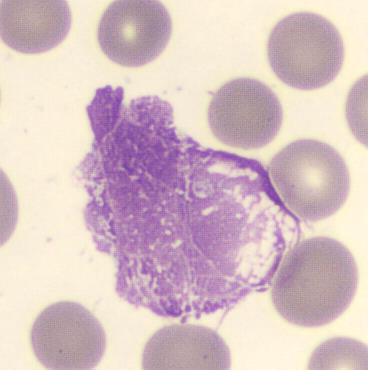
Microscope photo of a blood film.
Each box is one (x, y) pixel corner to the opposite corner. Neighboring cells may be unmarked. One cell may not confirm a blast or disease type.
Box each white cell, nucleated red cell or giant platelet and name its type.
Lysed cell: (78, 95) to (292, 327)